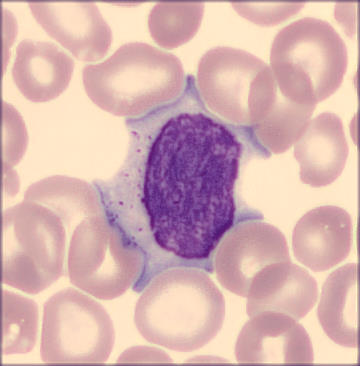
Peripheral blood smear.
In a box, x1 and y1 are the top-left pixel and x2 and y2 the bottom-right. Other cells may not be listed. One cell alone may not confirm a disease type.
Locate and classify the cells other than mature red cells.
Large granular lymphocyte: x1=103 y1=82 x2=243 y2=292